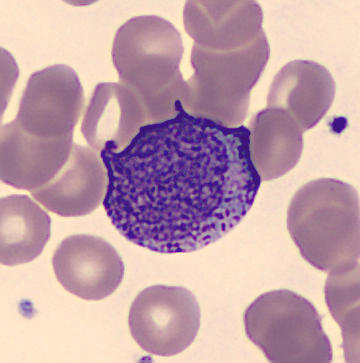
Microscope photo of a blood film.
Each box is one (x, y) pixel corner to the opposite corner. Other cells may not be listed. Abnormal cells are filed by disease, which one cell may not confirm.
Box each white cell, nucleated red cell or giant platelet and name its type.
Myelocyte: (100, 101) to (262, 254)